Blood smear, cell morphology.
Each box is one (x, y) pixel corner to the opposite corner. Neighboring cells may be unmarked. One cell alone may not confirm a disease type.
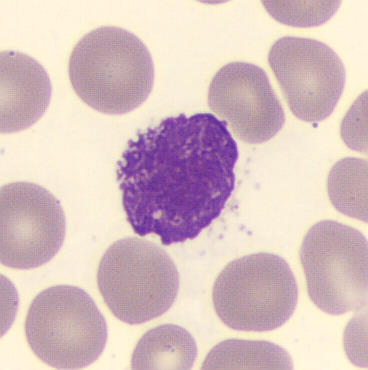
(114, 108) to (239, 246): lysed cell